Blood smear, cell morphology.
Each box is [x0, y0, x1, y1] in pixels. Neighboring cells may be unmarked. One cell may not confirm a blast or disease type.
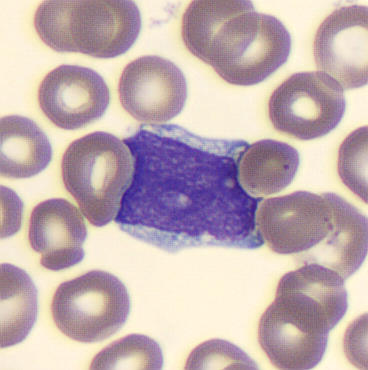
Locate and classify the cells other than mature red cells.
Myeloblast: [109, 118, 268, 256]